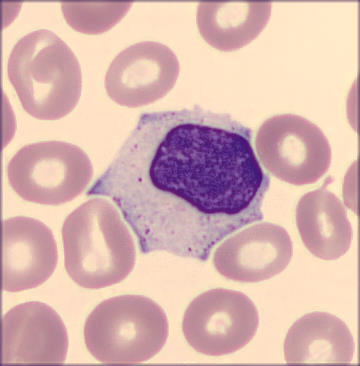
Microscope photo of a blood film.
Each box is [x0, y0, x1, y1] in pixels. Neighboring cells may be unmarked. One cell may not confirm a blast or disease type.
[97, 105, 269, 262]: large granular lymphocyte